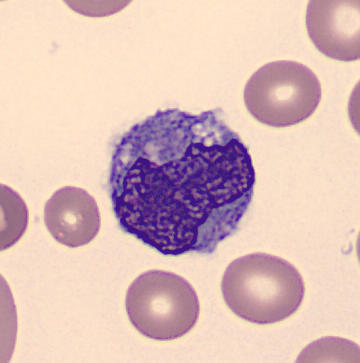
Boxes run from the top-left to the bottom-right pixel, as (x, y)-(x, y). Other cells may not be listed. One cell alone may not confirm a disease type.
Blood smear, cell morphology.
(105, 103)-(257, 256): monoblast